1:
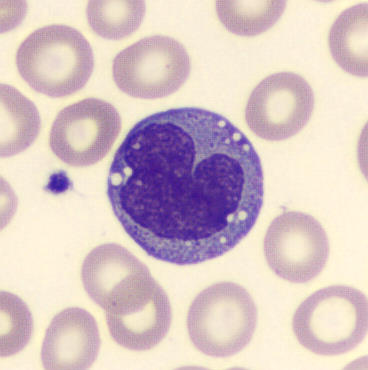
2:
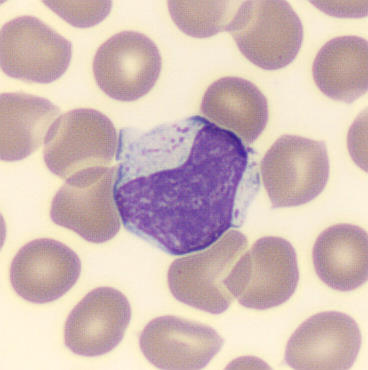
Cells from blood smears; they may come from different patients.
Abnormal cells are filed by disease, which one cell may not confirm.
1: monocyte
2: large granular lymphocyte